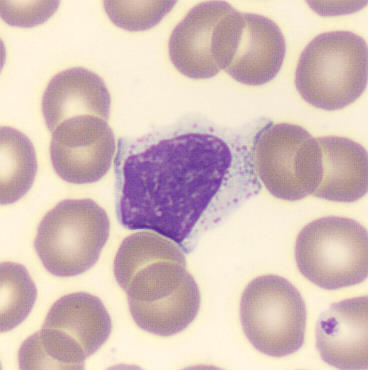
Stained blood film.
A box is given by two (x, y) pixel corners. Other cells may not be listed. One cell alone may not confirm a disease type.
Large granular lymphocyte: (113, 113)-(260, 256)